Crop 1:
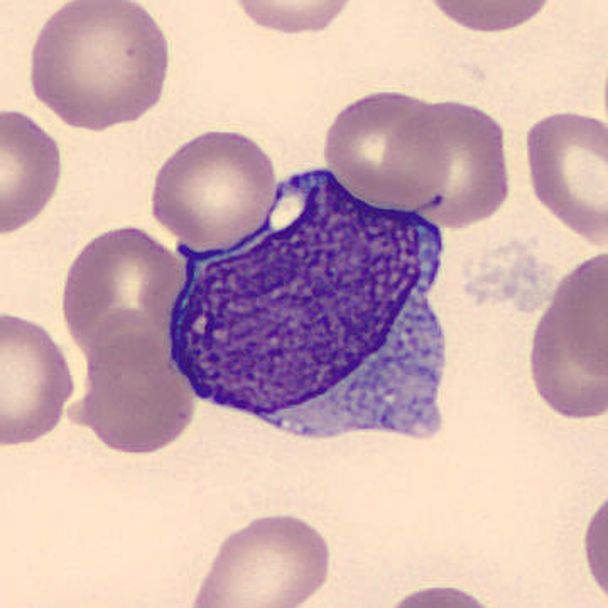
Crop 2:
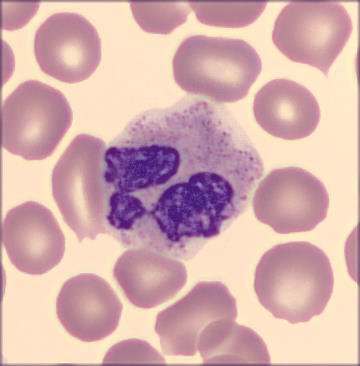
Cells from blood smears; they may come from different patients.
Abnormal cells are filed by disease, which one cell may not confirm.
Crop 1: myeloblast
Crop 2: neutrophil